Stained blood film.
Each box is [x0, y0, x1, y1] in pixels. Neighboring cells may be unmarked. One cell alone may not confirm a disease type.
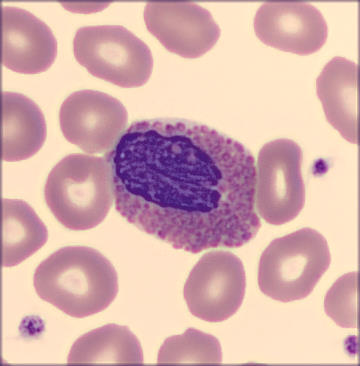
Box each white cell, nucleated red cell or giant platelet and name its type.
Eosinophil: [106, 115, 260, 255]